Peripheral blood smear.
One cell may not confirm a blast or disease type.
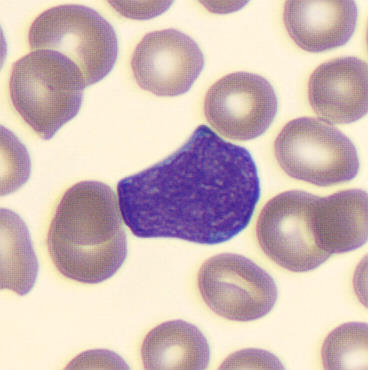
Classified as an undifferentiated blast.